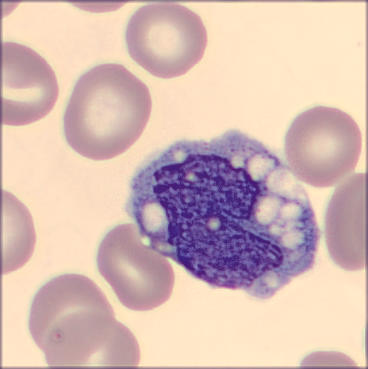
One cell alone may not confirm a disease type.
Peripheral blood smear.
The cell is a monocyte.